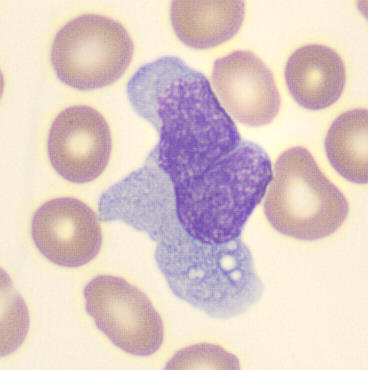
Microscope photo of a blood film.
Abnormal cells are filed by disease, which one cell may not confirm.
Cell type: monocyte.